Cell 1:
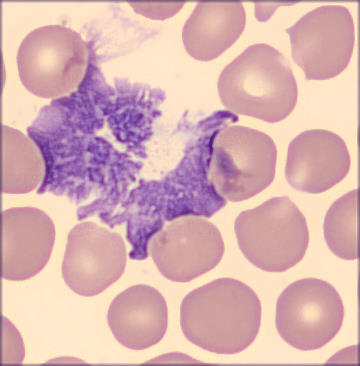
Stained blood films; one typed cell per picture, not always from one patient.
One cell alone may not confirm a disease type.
Lysed cell.
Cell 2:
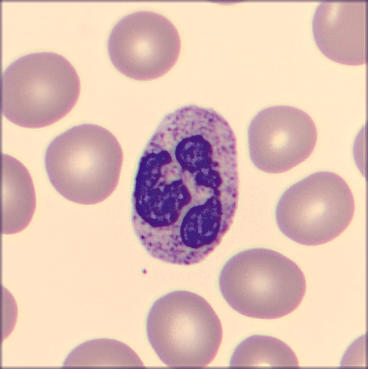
Neutrophil.
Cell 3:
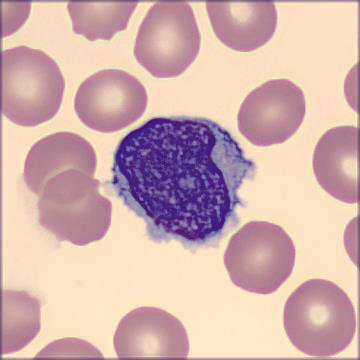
Chronic lymphocytic leukemia cell.
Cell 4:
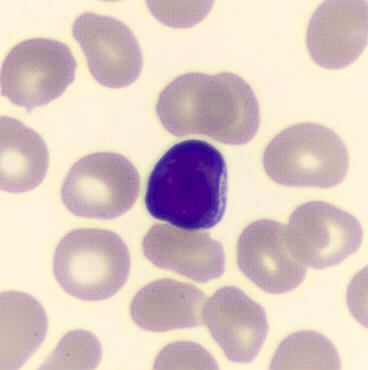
Chronic lymphocytic leukemia cell.
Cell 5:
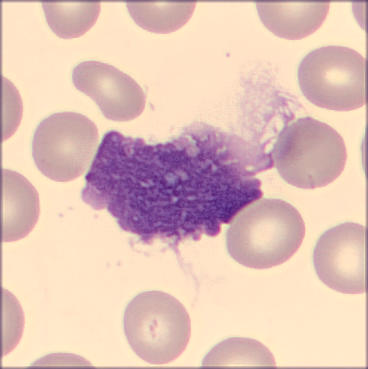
Lysed cell.
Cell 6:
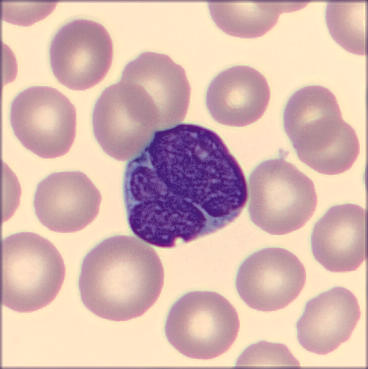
Lymphoblast.
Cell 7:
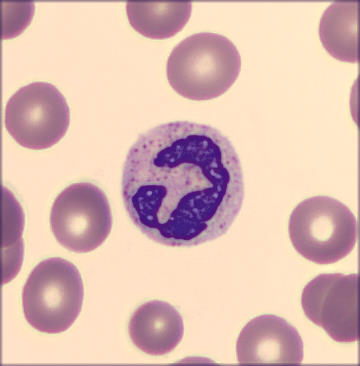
Neutrophil.
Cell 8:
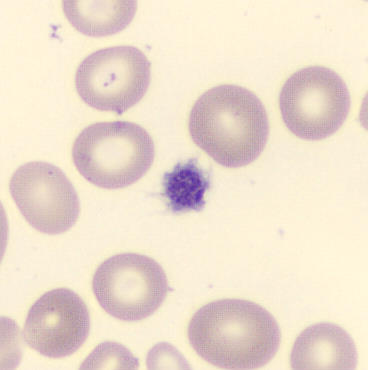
Giant platelet.